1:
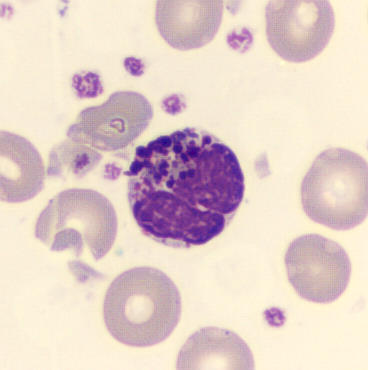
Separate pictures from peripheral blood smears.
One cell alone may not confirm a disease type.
Basophil.
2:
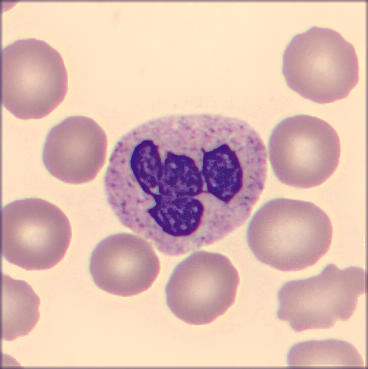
Neutrophil.
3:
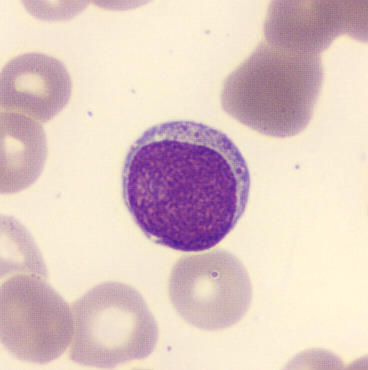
Myeloblast.
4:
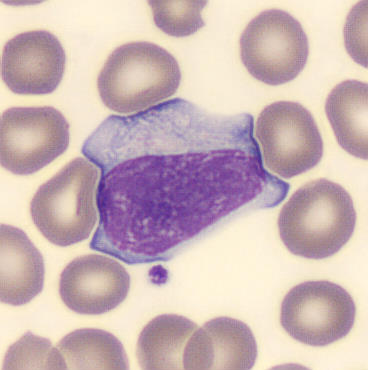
Hyperbasophilic/activated lymphocyte.
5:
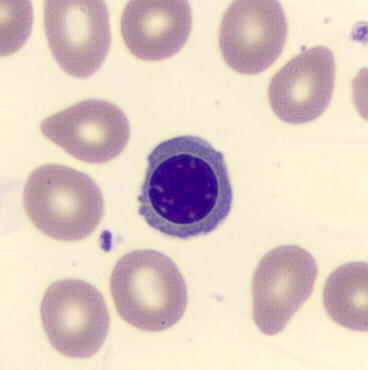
Erythroblast.
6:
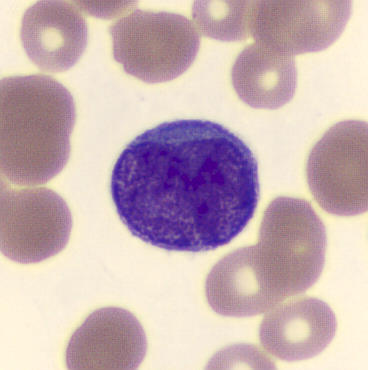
Monoblast.